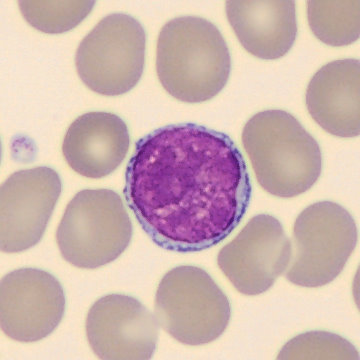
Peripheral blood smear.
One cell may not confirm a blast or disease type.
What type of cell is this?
The cell is a chronic lymphocytic leukemia cell.